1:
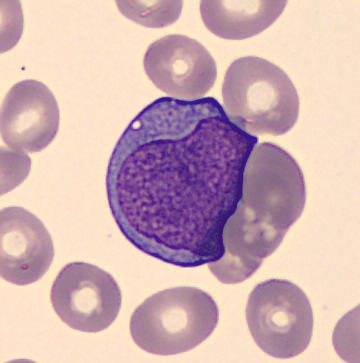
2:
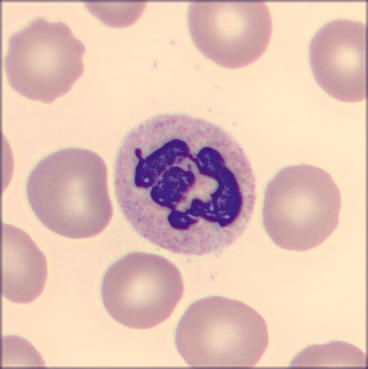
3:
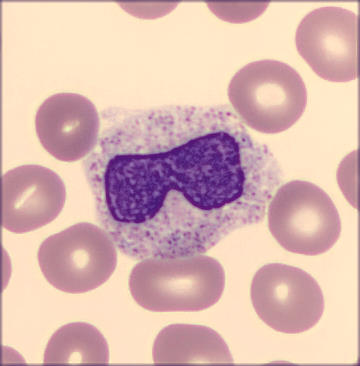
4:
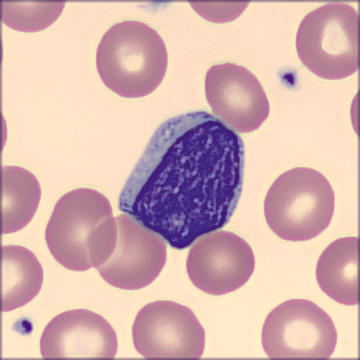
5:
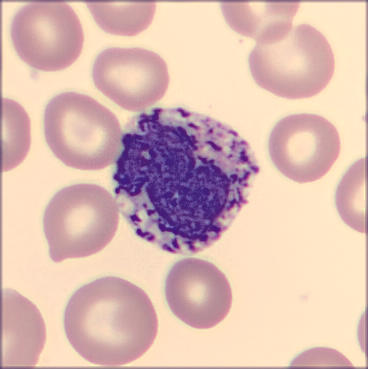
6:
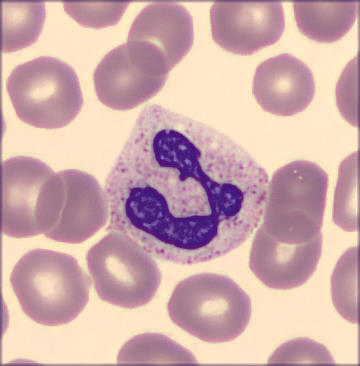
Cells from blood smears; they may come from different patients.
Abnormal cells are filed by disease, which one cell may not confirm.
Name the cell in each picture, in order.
1: myeloblast
2: neutrophil
3: neutrophil
4: chronic lymphocytic leukemia cell
5: basophil
6: neutrophil